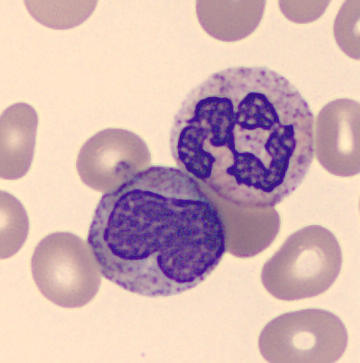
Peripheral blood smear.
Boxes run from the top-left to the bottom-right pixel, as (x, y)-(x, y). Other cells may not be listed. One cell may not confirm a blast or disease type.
(84, 163)-(227, 299): metamyelocyte